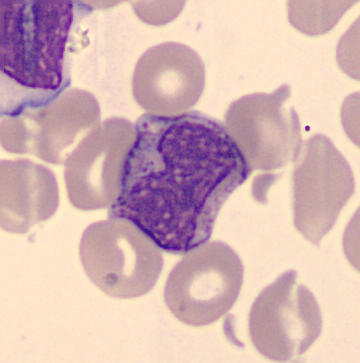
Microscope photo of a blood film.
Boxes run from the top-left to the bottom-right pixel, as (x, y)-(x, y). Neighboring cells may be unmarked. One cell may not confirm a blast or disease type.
Metamyelocyte: (106, 106)-(250, 253)